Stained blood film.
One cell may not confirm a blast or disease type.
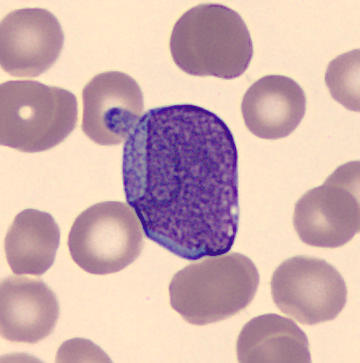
Classified as a myeloblast.